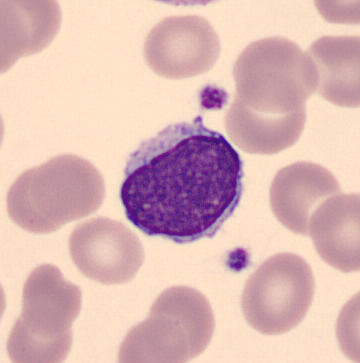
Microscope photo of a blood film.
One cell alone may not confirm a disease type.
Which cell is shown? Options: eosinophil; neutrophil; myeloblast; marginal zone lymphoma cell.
This is a marginal zone lymphoma cell.